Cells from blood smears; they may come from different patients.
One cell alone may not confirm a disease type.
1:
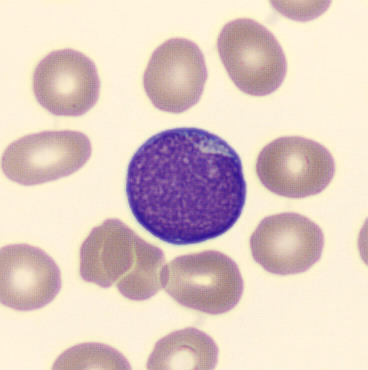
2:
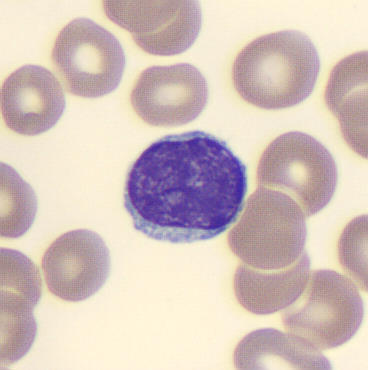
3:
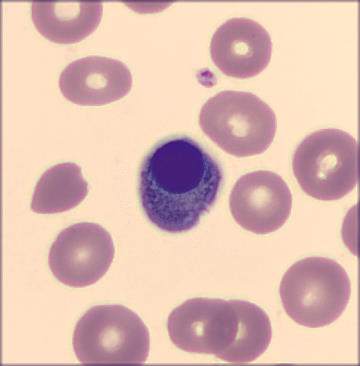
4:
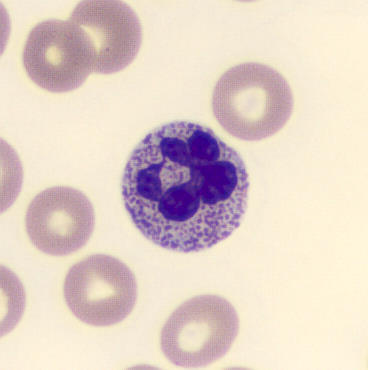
1: myeloblast
2: chronic lymphocytic leukemia cell
3: erythroblast
4: neutrophil